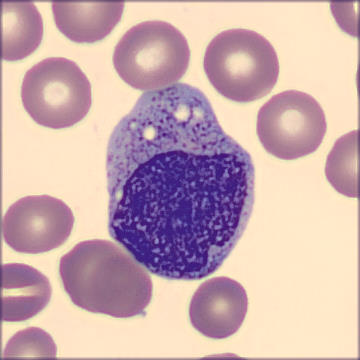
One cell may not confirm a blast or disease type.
Stained blood film.
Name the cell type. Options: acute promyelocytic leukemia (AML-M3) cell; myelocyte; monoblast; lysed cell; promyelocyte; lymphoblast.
The cell is an acute promyelocytic leukemia (AML-M3) cell.